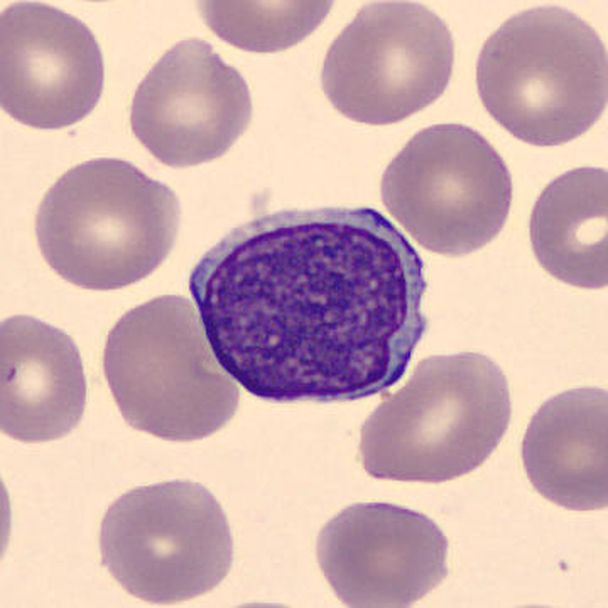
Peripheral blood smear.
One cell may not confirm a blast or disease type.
This is a marginal zone lymphoma cell.